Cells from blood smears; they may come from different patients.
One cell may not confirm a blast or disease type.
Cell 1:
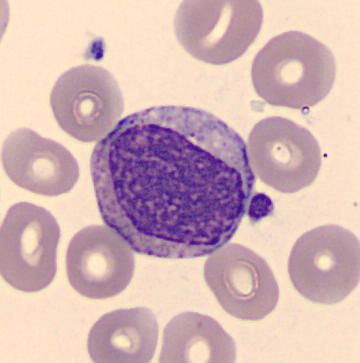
Myelocyte.
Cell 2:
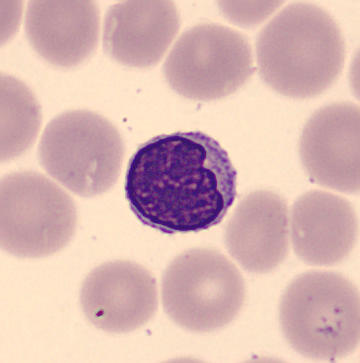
Lymphocyte.
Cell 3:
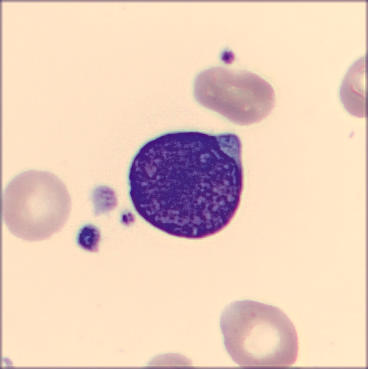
Lymphoblast.
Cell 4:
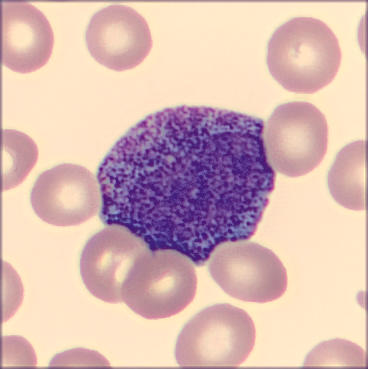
Promyelocyte.